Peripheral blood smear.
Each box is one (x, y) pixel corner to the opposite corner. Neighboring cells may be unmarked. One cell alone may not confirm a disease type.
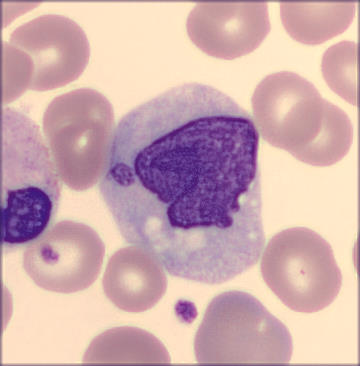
Monocyte: (100, 82) to (262, 286)